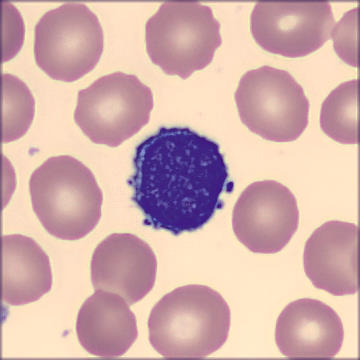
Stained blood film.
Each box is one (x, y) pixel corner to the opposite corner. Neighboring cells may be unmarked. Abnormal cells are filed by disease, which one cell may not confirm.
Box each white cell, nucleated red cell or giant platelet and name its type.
Chronic lymphocytic leukemia cell: (129, 123) to (229, 235)